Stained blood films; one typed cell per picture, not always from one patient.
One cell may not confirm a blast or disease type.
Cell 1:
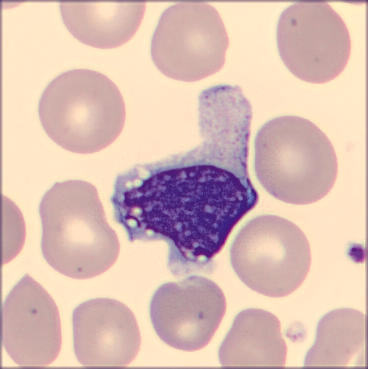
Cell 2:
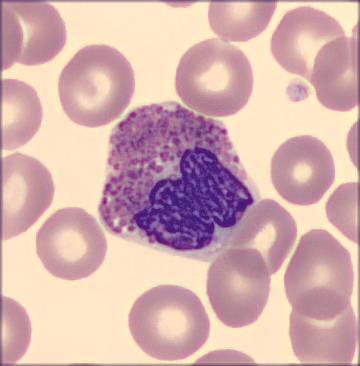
Cell 1: large granular lymphocyte
Cell 2: eosinophil